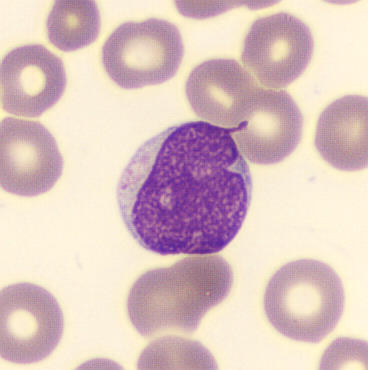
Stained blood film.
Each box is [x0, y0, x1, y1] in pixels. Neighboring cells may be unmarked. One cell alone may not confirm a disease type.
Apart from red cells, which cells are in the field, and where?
Monoblast: [114, 119, 255, 260]